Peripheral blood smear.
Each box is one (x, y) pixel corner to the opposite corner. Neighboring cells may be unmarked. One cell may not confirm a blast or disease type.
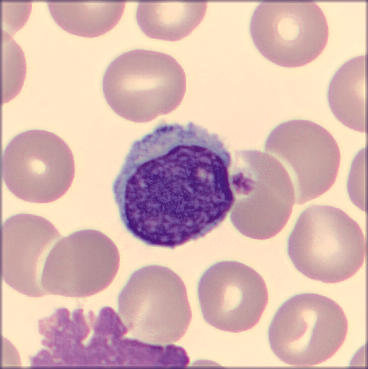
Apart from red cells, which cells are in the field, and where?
Lysed cell: (28, 297) to (214, 367)
Chronic lymphocytic leukemia cell: (112, 120) to (235, 249)